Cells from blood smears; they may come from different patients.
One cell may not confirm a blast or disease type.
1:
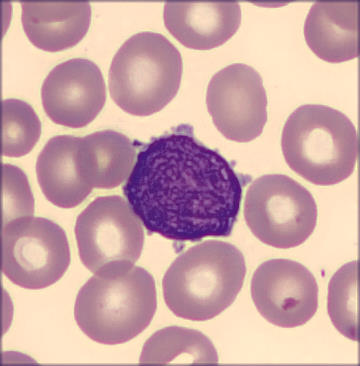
Sézary cell.
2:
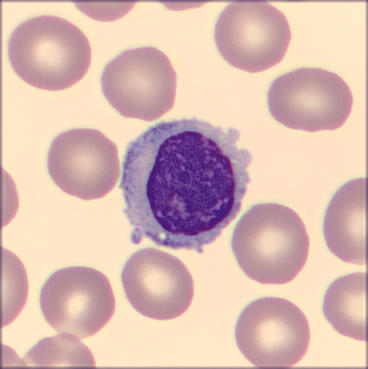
Lymphocyte.